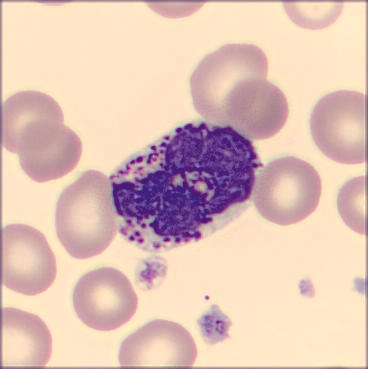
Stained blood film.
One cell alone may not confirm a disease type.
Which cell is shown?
Basophil.